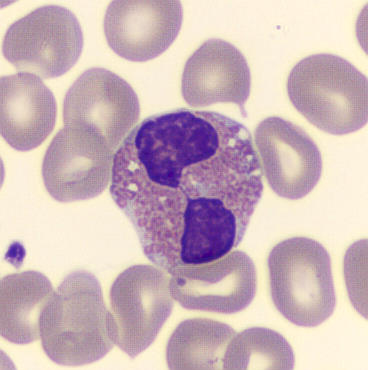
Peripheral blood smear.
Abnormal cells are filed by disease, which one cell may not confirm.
Classified as an eosinophil.